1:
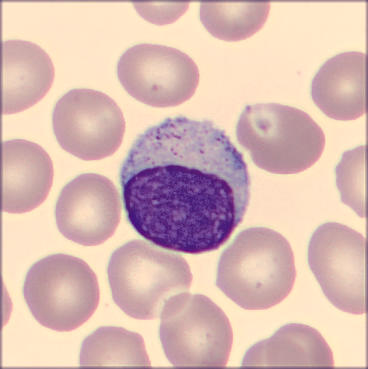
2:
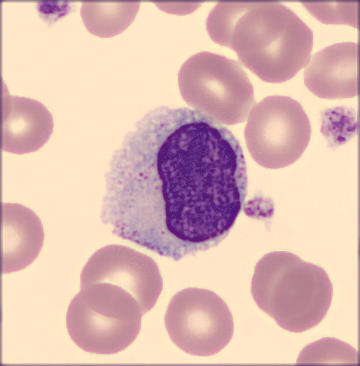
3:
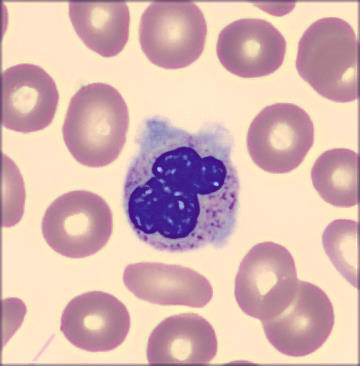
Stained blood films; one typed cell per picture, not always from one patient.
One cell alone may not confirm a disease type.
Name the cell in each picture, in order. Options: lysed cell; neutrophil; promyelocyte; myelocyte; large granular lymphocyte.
1: large granular lymphocyte
2: large granular lymphocyte
3: neutrophil